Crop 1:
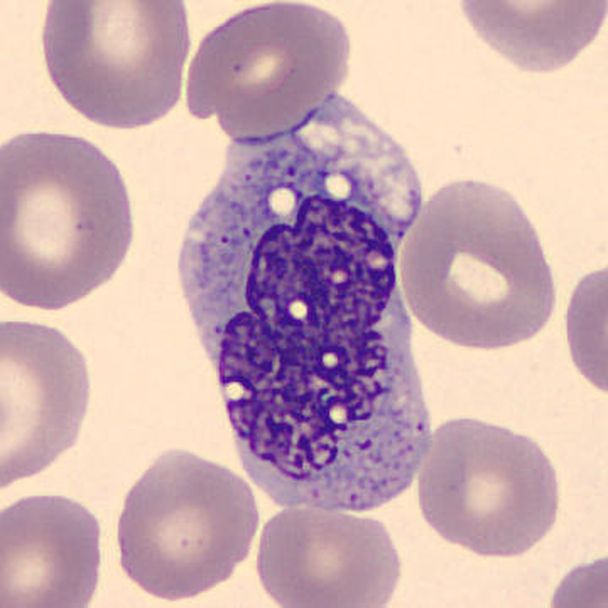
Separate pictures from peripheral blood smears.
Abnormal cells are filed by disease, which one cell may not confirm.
Monocyte.
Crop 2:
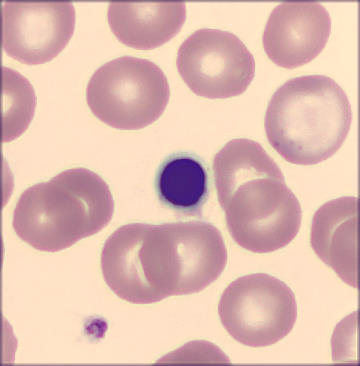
Erythroblast.
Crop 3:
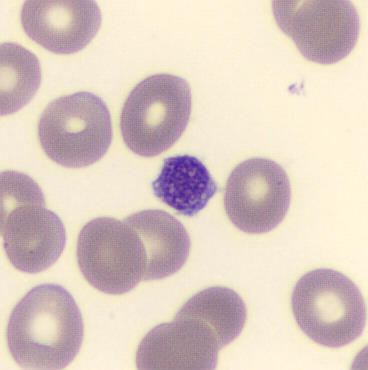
Giant platelet.
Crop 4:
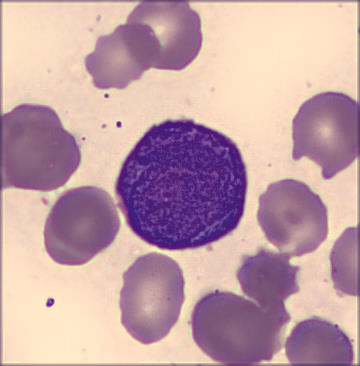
Acute promyelocytic leukemia (AML-M3) cell.
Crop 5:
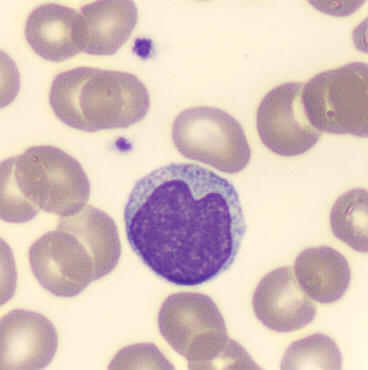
Large granular lymphocyte.
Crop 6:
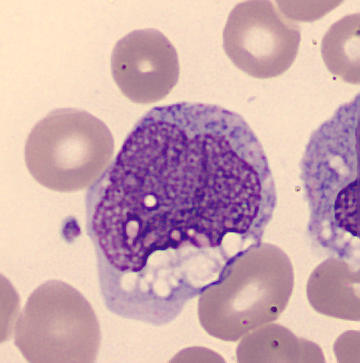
Monoblast.